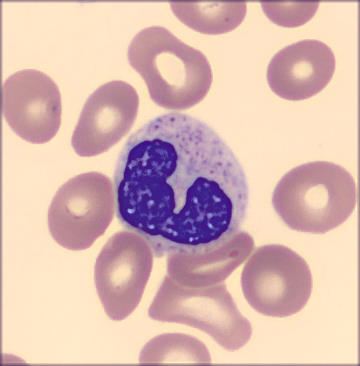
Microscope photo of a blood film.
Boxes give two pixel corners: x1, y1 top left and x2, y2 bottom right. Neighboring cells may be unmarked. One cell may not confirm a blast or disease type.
x1=111 y1=113 x2=252 y2=271: neutrophil